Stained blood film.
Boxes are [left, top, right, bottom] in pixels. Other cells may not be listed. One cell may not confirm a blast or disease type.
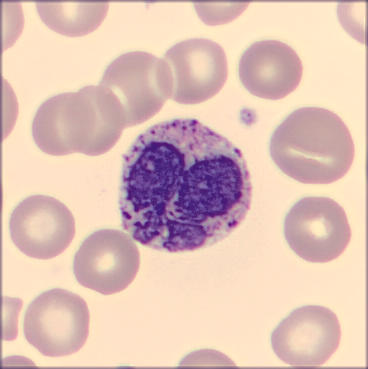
[115, 117, 254, 255]: basophil